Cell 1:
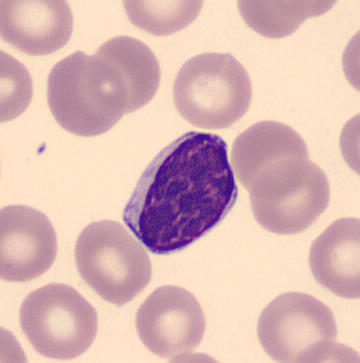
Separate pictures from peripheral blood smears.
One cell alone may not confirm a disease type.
Chronic lymphocytic leukemia cell.
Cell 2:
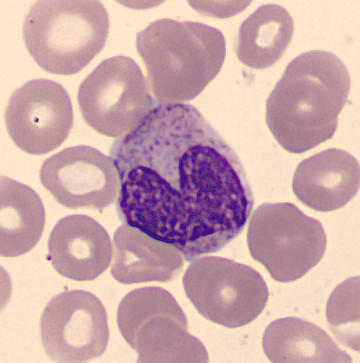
Metamyelocyte.
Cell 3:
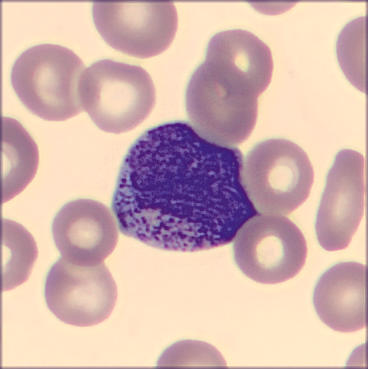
Myelocyte.
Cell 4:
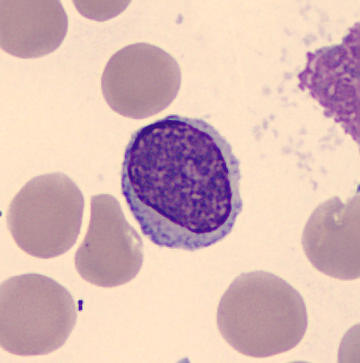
Chronic lymphocytic leukemia cell.